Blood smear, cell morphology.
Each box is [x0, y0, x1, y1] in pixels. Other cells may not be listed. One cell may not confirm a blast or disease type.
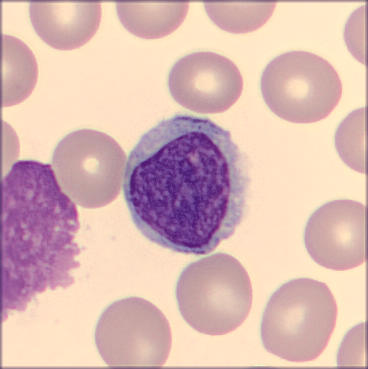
Lysed cell: [0, 162, 84, 297]
Chronic lymphocytic leukemia cell: [122, 114, 249, 258]